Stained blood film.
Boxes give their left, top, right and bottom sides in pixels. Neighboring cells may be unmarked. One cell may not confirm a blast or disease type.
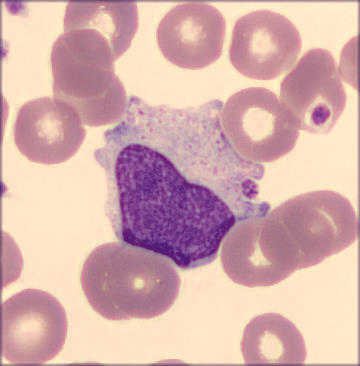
Large granular lymphocyte: left=95, top=98, right=260, bottom=271